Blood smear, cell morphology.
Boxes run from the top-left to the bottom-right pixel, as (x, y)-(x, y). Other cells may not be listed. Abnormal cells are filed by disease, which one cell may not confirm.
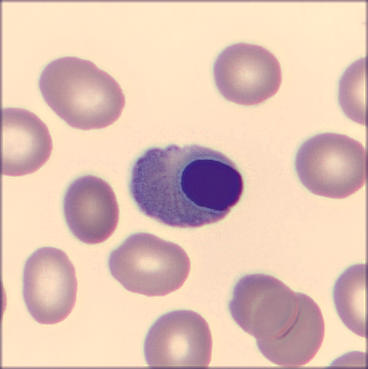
(127, 140)-(243, 229): erythroblast